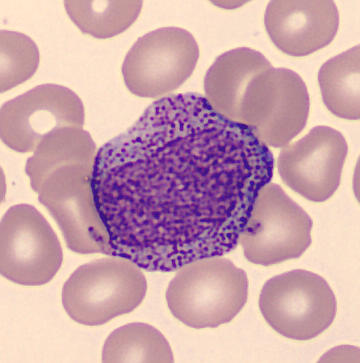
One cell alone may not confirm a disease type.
Microscope photo of a blood film.
The cell is a promyelocyte.